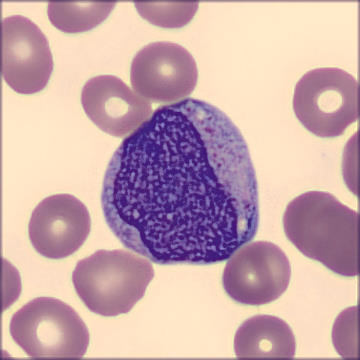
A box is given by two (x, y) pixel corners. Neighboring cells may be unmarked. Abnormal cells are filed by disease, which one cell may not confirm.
Microscope photo of a blood film.
(99, 98)-(261, 268): acute promyelocytic leukemia (AML-M3) cell